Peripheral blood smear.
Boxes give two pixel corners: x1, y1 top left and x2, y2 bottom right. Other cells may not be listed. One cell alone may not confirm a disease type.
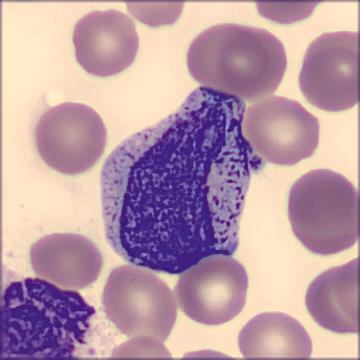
Acute promyelocytic leukemia (AML-M3) cell: x1=98 y1=85 x2=252 y2=278